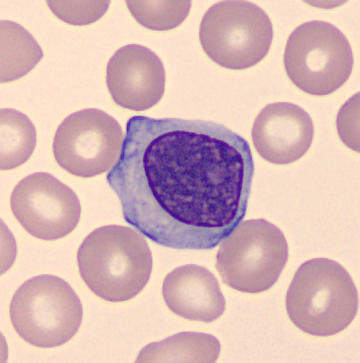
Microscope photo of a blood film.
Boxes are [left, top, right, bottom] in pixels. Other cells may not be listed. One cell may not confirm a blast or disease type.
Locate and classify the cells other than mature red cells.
Hyperbasophilic/activated lymphocyte: [106, 113, 255, 252]